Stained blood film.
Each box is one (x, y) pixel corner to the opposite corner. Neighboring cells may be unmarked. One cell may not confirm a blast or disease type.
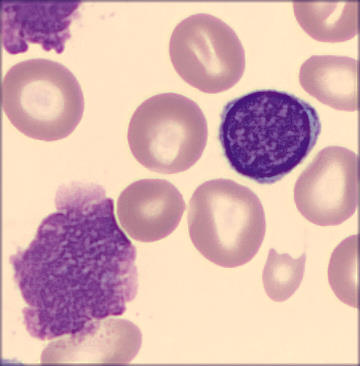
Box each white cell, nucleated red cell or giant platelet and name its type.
Lysed cell: (0, 0) to (59, 64)
Lysed cell: (7, 199) to (130, 327)
Chronic lymphocytic leukemia cell: (217, 87) to (319, 182)
3 cells are marked: lysed cell (2) and chronic lymphocytic leukemia cell (1).